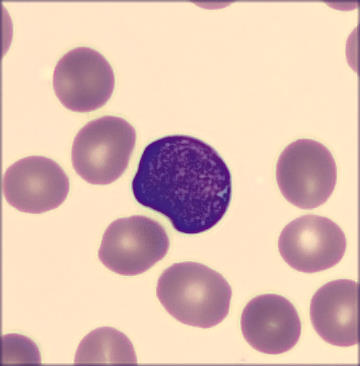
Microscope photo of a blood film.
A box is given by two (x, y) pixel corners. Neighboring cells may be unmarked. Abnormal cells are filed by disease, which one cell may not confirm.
Follicular lymphoma cell: (131, 132)-(233, 235)